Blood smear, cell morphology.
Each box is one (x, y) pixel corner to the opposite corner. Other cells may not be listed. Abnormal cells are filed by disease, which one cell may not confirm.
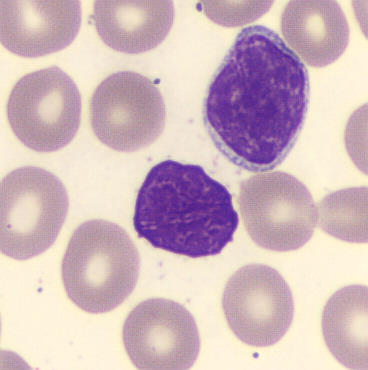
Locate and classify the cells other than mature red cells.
Lysed cell: (131, 156) to (240, 259)
Chronic lymphocytic leukemia cell: (195, 4) to (299, 180)